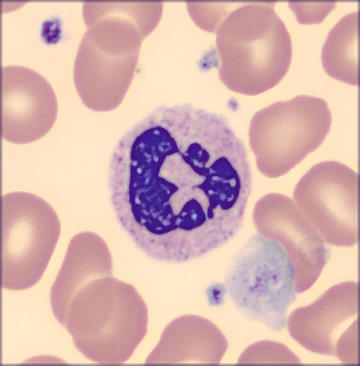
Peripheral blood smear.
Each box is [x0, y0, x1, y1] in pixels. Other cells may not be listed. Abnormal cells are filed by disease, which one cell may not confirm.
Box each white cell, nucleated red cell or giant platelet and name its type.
Neutrophil: [104, 102, 251, 265]